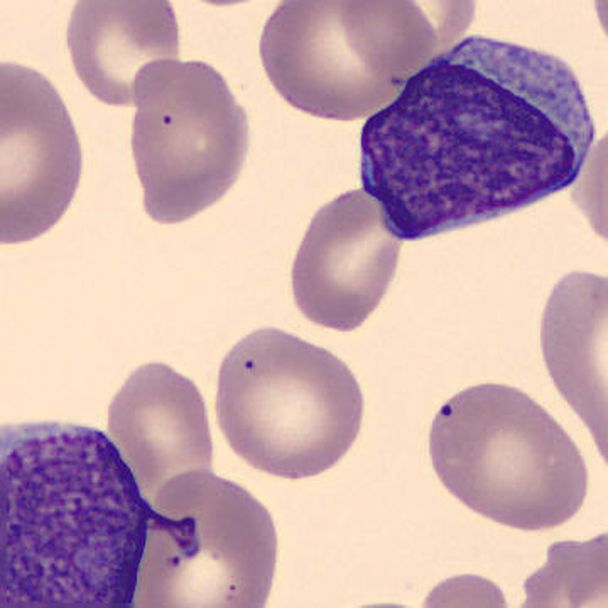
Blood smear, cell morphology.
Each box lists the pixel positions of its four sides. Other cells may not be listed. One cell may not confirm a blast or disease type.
Myeloblast: left=7, top=444, right=167, bottom=608
Myeloblast: left=348, top=13, right=596, bottom=249